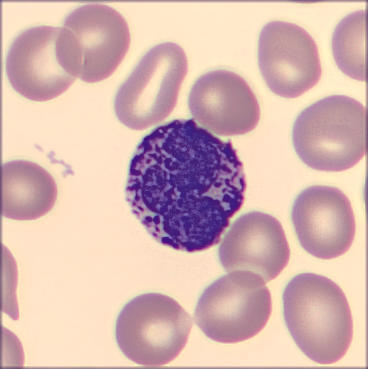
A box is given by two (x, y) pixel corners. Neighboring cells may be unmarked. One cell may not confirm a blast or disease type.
Microscope photo of a blood film.
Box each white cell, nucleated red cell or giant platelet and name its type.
Basophil: (122, 118)-(247, 253)